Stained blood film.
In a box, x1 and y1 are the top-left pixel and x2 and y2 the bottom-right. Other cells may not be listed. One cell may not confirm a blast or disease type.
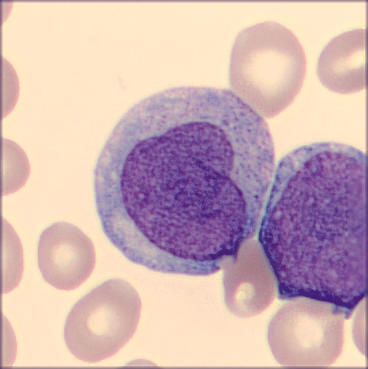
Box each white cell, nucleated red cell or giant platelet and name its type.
Monoblast: x1=91 y1=84 x2=273 y2=278
Monoblast: x1=243 y1=128 x2=357 y2=309